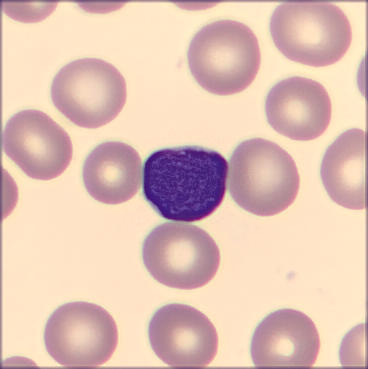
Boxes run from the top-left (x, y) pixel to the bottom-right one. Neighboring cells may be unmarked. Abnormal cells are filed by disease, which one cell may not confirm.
Stained blood film.
Follicular lymphoma cell: (140, 142) to (228, 221)